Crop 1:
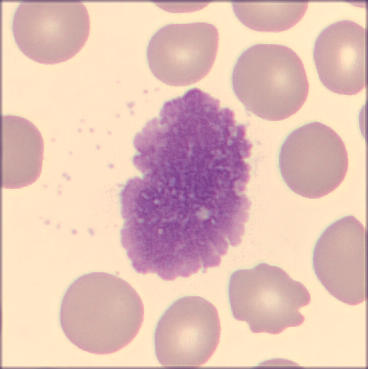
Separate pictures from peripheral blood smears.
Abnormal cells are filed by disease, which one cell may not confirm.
Lysed cell.
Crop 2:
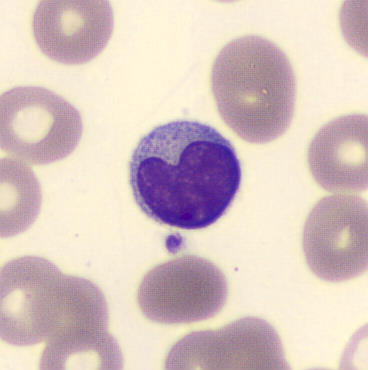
Lymphocyte.
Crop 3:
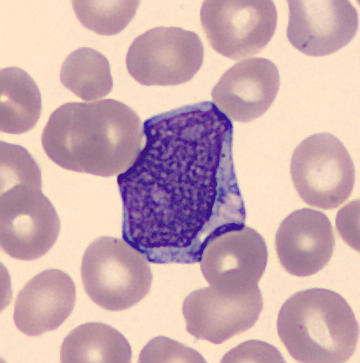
Myeloblast.
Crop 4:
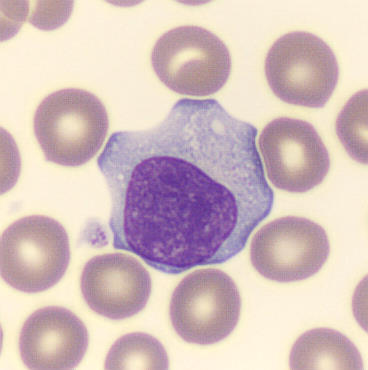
Hyperbasophilic/activated lymphocyte.
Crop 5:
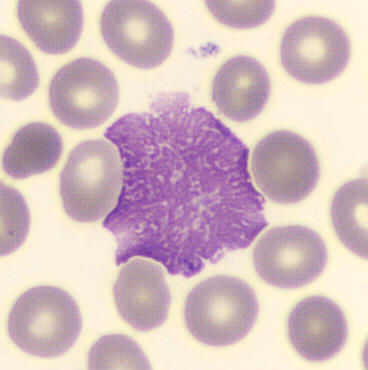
Lysed cell.
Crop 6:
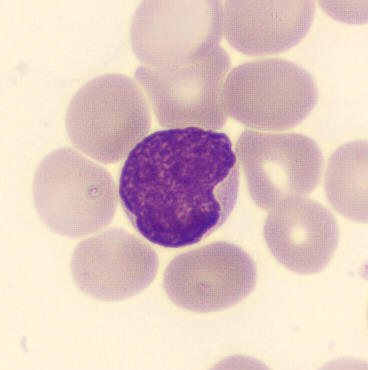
Myeloblast.
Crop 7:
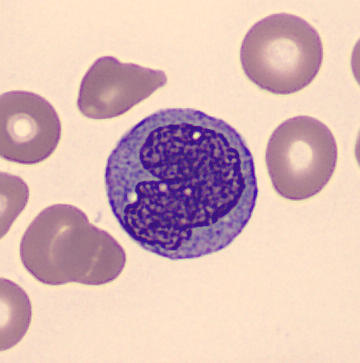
Monoblast.
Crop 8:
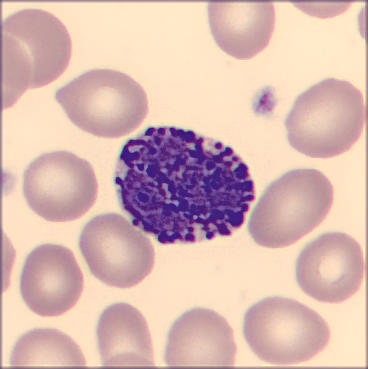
Basophil.